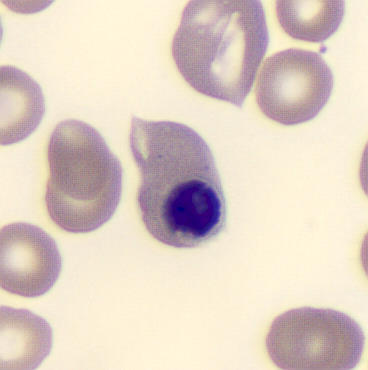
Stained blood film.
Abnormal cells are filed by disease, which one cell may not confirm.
The cell is an erythroblast.